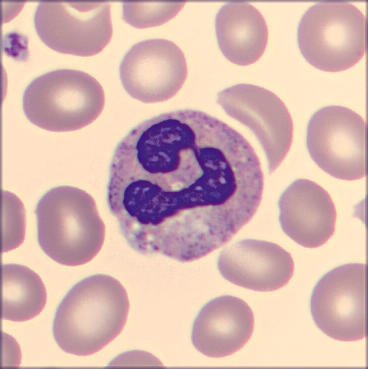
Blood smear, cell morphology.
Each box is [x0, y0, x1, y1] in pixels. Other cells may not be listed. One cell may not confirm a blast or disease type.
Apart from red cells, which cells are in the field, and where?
Neutrophil: [104, 108, 263, 262]